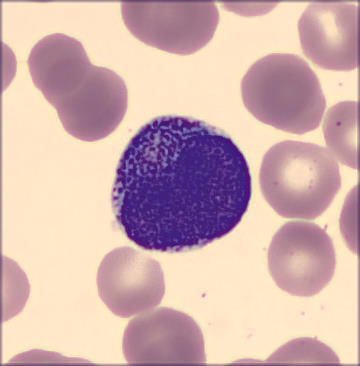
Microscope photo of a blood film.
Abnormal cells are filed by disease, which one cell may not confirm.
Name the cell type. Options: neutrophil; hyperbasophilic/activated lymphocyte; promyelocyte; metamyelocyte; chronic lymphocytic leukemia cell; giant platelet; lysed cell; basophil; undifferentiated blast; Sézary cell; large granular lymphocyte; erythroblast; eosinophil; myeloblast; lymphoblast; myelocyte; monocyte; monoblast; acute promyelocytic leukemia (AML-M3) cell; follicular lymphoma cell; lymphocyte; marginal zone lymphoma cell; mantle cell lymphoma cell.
Acute promyelocytic leukemia (AML-M3) cell.